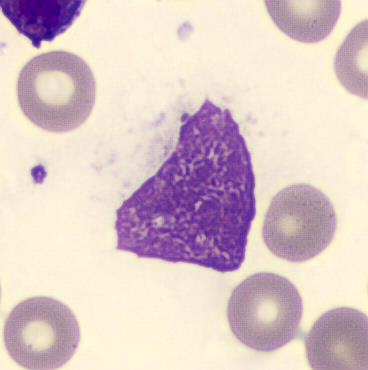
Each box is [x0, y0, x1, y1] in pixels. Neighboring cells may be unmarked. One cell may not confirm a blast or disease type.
Blood smear, cell morphology.
Lysed cell: [113, 99, 258, 274]